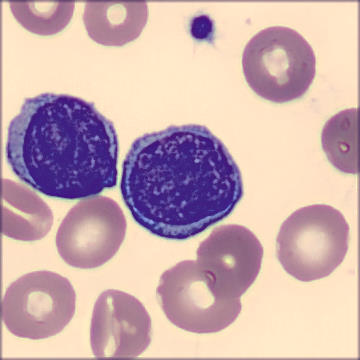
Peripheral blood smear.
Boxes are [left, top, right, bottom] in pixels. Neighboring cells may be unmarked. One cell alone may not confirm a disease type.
Lymphocyte: [5, 90, 118, 201]
Lymphocyte: [119, 121, 244, 241]